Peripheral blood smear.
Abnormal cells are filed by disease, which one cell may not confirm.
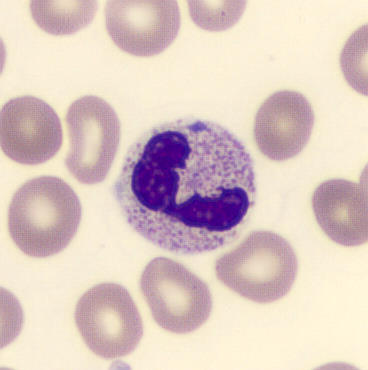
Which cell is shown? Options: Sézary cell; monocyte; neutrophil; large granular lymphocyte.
Neutrophil.